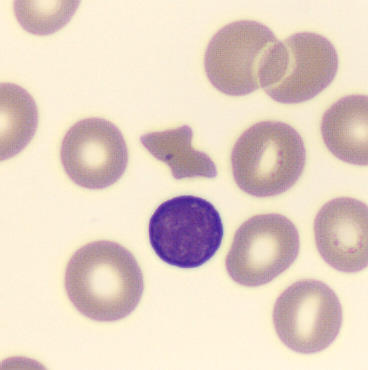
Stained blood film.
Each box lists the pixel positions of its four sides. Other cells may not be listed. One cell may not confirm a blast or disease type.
Follicular lymphoma cell: left=145, top=192, right=226, bottom=270